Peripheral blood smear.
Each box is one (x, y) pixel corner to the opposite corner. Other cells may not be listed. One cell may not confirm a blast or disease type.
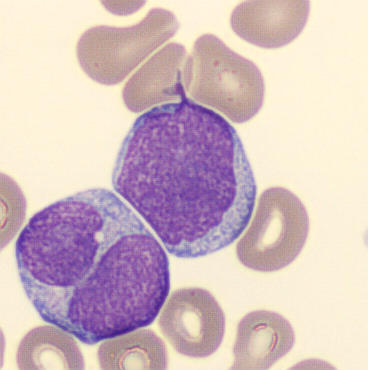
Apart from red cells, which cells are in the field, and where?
Monoblast: (9, 181) to (149, 328)
Monoblast: (108, 95) to (260, 260)